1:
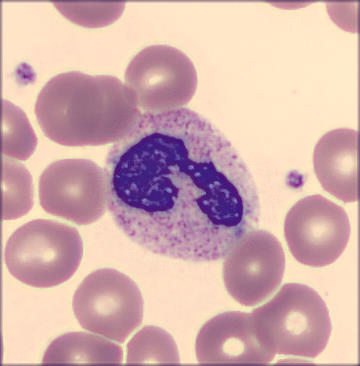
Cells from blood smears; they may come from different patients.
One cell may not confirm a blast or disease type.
Neutrophil.
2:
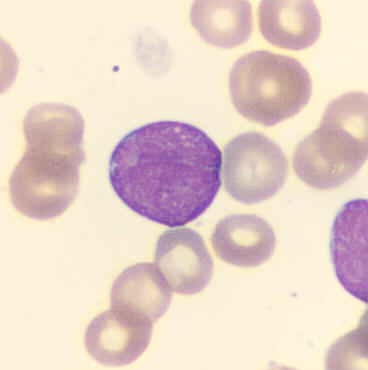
Lymphoblast.
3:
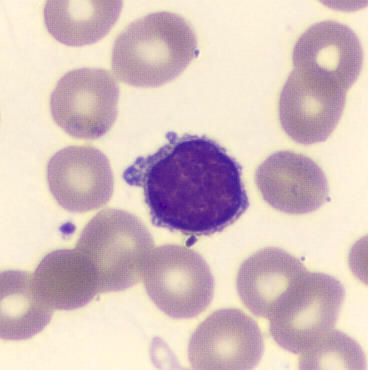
Lymphocyte.
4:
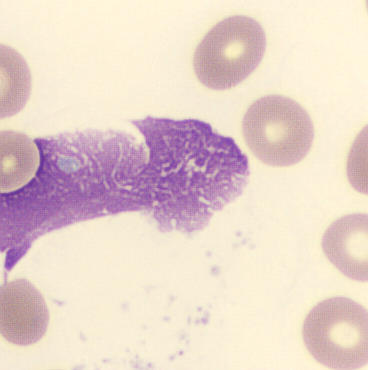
Lysed cell.